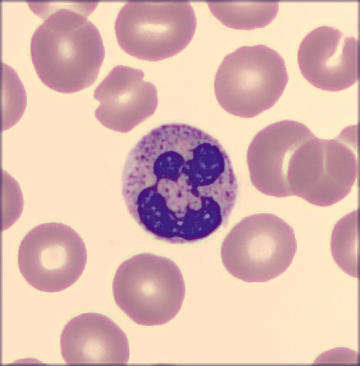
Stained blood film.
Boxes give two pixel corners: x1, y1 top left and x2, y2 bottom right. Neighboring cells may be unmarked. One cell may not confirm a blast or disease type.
x1=122 y1=121 x2=239 y2=246: neutrophil